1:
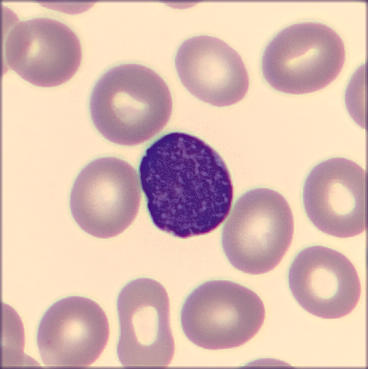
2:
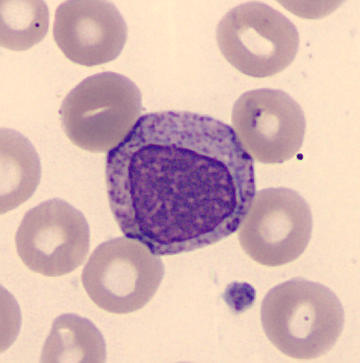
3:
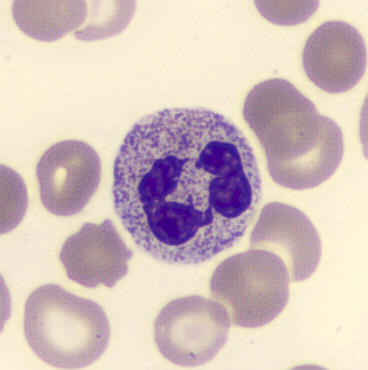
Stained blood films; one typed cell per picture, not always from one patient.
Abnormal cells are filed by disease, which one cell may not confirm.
1: lymphoblast
2: myelocyte
3: neutrophil